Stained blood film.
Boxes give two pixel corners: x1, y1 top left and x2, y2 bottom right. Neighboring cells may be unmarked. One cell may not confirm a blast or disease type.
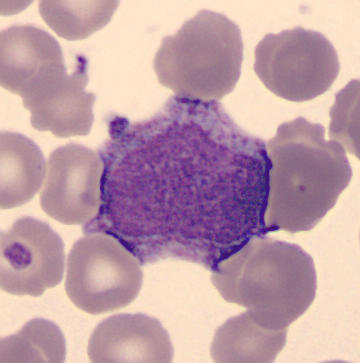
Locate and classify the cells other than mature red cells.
Promyelocyte: x1=74 y1=88 x2=256 y2=266